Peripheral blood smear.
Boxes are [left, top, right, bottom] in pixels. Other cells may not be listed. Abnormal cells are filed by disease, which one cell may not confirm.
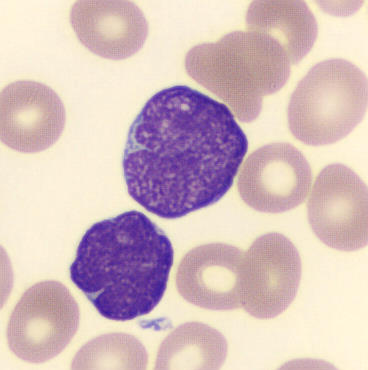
Mantle cell lymphoma cell: [69, 209, 174, 322]
Mantle cell lymphoma cell: [120, 83, 249, 221]